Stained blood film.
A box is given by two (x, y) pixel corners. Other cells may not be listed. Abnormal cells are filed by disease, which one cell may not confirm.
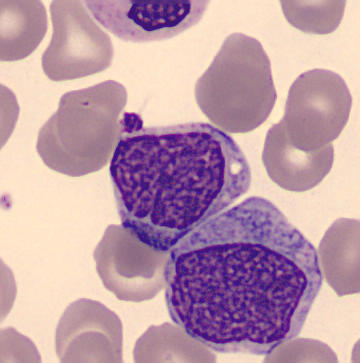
Myelocyte: (108, 117)-(250, 276)
Myelocyte: (163, 197)-(321, 357)